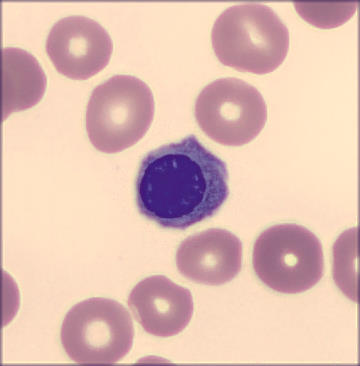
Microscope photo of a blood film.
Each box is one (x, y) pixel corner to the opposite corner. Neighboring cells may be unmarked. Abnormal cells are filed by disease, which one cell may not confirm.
Erythroblast: (133, 134) to (229, 230)